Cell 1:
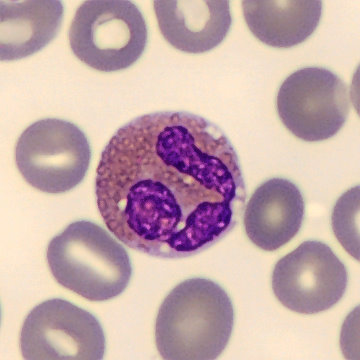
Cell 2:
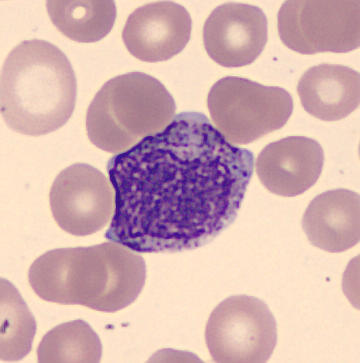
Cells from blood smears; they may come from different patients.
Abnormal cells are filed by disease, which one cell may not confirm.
Cell 1: eosinophil
Cell 2: metamyelocyte